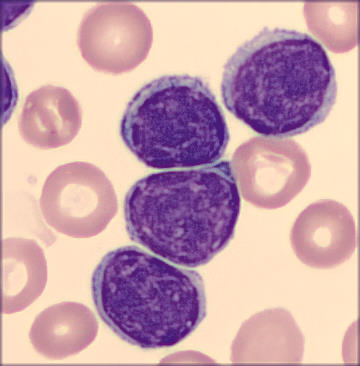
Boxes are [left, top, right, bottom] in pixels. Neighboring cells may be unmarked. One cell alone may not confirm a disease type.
Blood smear, cell morphology.
6 cells are marked: chronic lymphocytic leukemia cell (6).
Chronic lymphocytic leukemia cell: [0, 0, 44, 35]
Chronic lymphocytic leukemia cell: [0, 43, 19, 137]
Chronic lymphocytic leukemia cell: [91, 245, 205, 350]
Chronic lymphocytic leukemia cell: [118, 70, 229, 171]
Chronic lymphocytic leukemia cell: [122, 164, 241, 267]
Chronic lymphocytic leukemia cell: [221, 24, 336, 139]